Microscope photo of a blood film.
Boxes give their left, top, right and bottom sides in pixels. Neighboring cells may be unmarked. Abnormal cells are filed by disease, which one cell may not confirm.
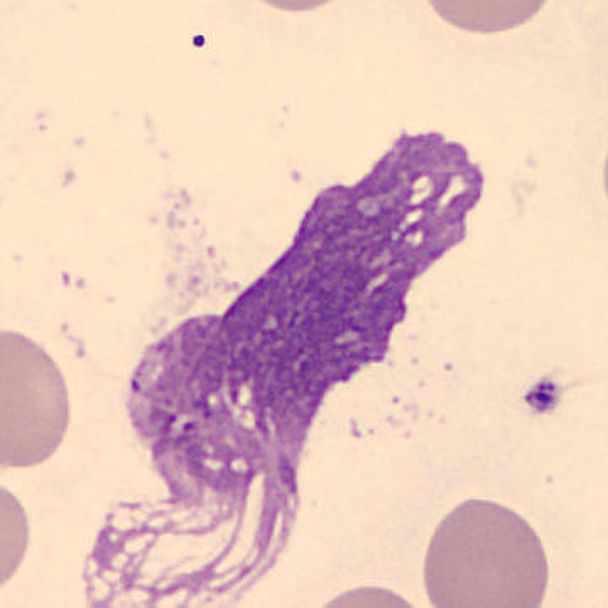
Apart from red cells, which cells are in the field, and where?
Lysed cell: left=130, top=129, right=430, bottom=441